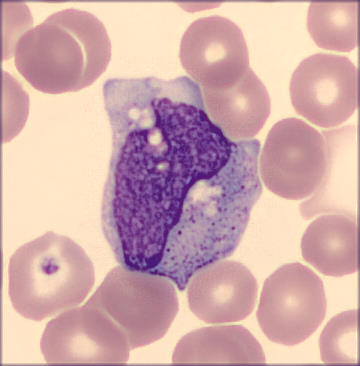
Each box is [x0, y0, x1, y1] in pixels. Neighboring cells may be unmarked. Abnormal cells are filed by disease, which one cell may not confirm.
Stained blood film.
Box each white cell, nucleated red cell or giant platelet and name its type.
Monocyte: [98, 70, 263, 289]